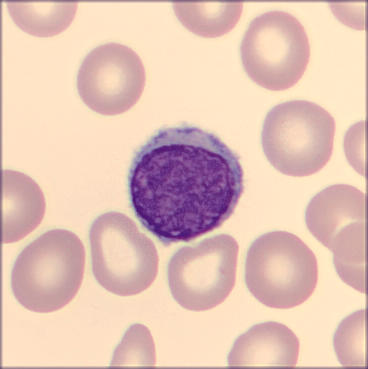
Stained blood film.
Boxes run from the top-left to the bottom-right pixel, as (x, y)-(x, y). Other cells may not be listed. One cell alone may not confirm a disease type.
(126, 123)-(244, 244): marginal zone lymphoma cell